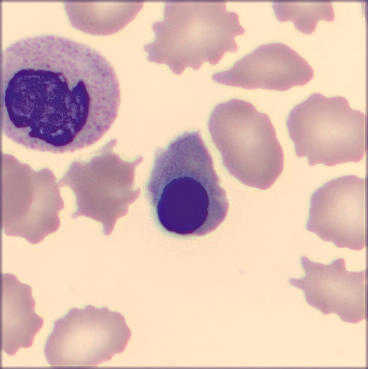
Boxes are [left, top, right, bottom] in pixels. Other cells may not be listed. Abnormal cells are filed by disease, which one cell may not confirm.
Blood smear, cell morphology.
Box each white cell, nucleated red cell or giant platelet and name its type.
Neutrophil: [0, 32, 149, 155]
Erythroblast: [146, 127, 227, 239]